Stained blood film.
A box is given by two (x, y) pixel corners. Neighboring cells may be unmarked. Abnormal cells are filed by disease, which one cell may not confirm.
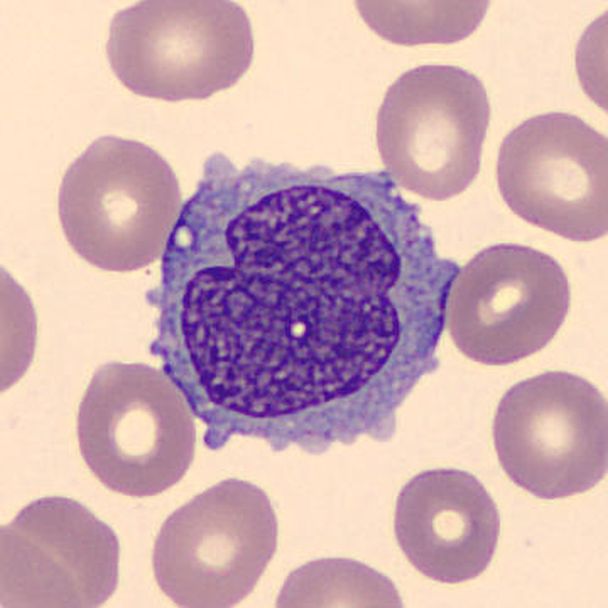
Monoblast: (148, 154)-(450, 460)